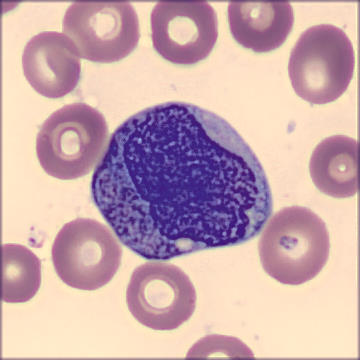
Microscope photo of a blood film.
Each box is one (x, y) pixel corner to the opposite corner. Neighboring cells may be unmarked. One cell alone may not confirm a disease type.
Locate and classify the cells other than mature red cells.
Acute promyelocytic leukemia (AML-M3) cell: (88, 99) to (275, 261)